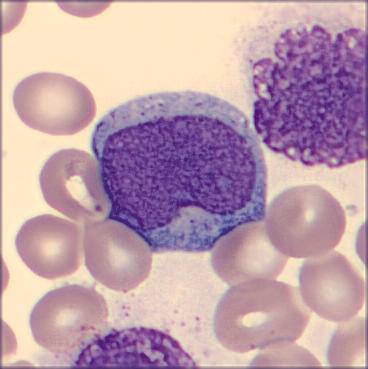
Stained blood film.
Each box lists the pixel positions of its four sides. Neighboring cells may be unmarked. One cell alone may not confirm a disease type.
Monoblast: left=88, top=87, right=268, bottom=254
Lysed cell: left=214, top=12, right=368, bottom=154